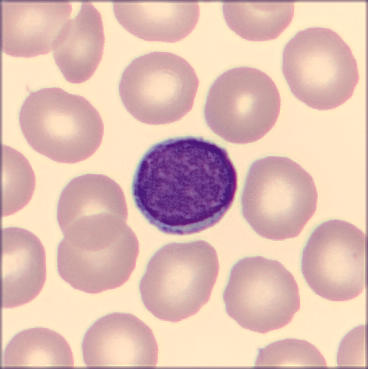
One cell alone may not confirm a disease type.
Peripheral blood smear.
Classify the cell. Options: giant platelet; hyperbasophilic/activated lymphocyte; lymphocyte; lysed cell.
Lymphocyte.